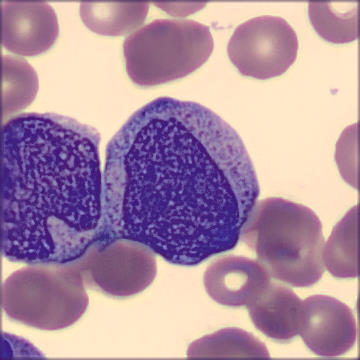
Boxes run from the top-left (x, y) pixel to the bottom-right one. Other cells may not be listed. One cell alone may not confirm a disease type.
Stained blood film.
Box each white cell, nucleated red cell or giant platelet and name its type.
Acute promyelocytic leukemia (AML-M3) cell: (1, 109) to (105, 267)
Acute promyelocytic leukemia (AML-M3) cell: (101, 97) to (259, 266)